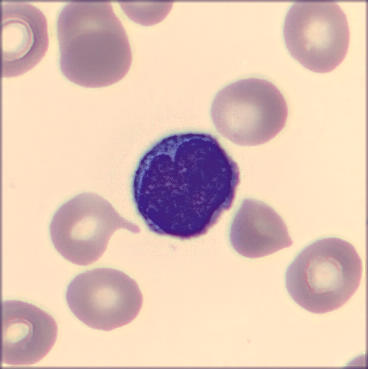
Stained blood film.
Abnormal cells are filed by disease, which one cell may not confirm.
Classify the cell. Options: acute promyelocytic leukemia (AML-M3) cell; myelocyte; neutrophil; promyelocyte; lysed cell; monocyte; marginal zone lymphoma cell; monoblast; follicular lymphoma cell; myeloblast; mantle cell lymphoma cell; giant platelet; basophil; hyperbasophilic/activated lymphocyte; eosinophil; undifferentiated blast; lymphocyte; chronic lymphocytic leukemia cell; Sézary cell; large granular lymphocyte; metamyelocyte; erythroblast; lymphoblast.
Acute promyelocytic leukemia (AML-M3) cell.